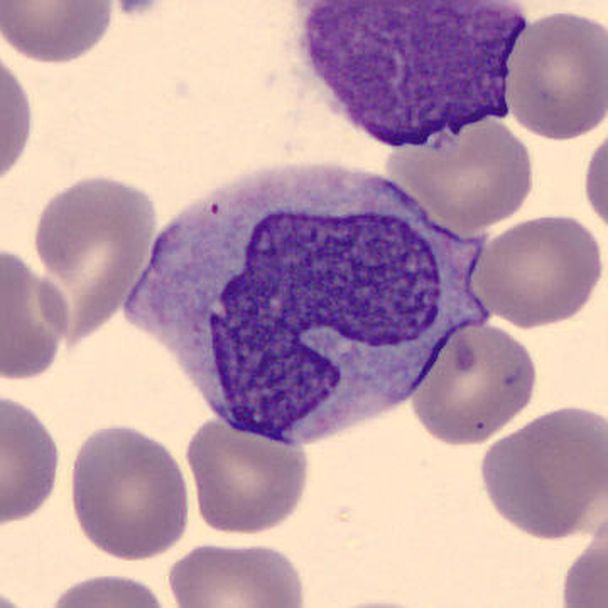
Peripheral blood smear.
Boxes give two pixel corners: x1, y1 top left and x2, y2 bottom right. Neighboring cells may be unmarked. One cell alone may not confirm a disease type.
Monocyte: x1=127 y1=163 x2=489 y2=448